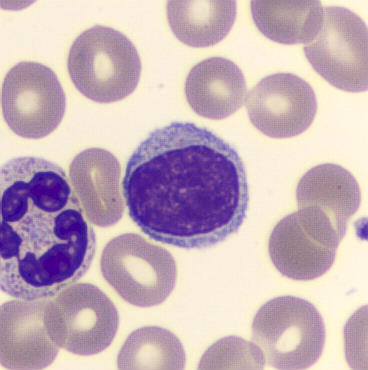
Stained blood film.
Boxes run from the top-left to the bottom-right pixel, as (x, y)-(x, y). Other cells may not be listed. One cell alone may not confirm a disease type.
Chronic lymphocytic leukemia cell: (122, 119)-(252, 251)